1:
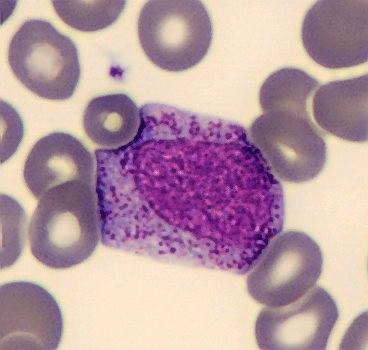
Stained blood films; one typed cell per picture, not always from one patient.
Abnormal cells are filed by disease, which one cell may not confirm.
Promyelocyte.
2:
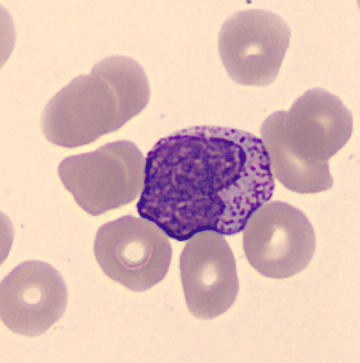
Metamyelocyte.
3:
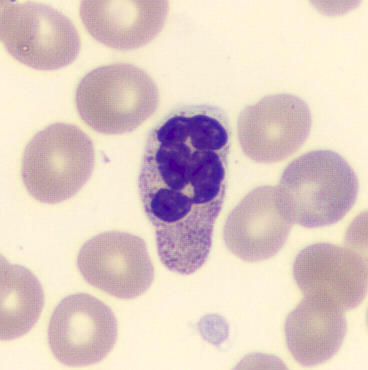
Neutrophil.
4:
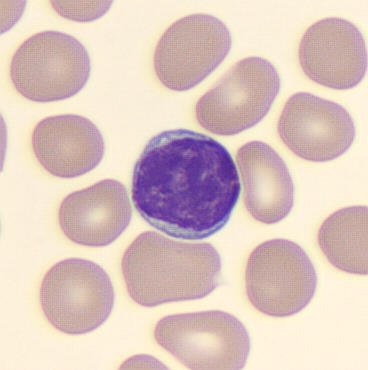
Chronic lymphocytic leukemia cell.